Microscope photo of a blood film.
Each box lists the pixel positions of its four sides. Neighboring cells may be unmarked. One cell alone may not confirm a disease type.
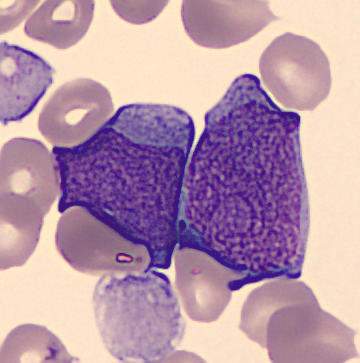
Myeloblast: left=50, top=102, right=194, bottom=270
Myeloblast: left=180, top=74, right=313, bottom=291